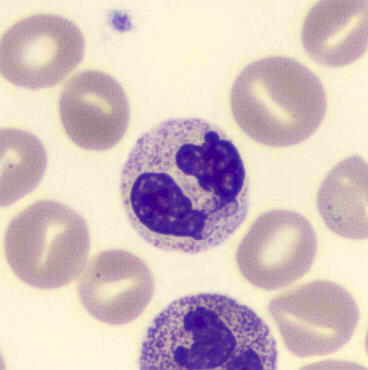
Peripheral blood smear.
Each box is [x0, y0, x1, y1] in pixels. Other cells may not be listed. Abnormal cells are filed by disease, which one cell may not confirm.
[119, 115, 253, 256]: neutrophil